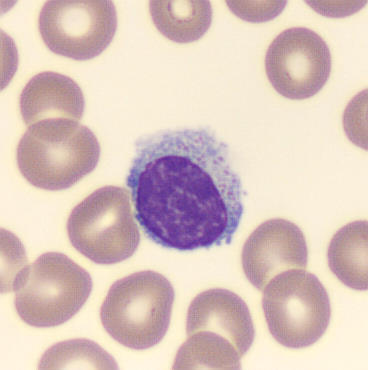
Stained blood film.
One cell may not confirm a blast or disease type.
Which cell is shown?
Large granular lymphocyte.